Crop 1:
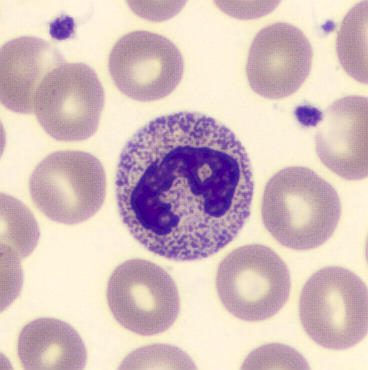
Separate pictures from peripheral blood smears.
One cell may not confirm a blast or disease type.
Neutrophil.
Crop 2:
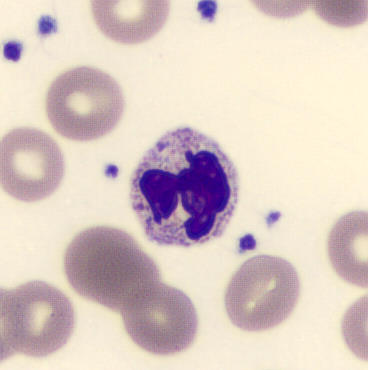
Neutrophil.
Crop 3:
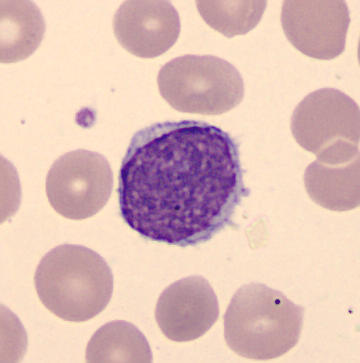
Mantle cell lymphoma cell.